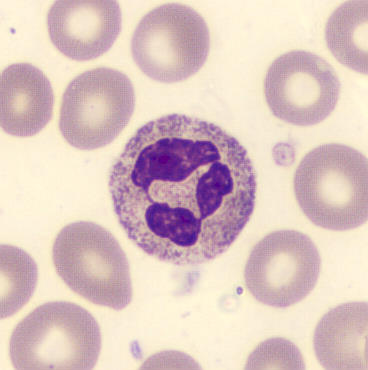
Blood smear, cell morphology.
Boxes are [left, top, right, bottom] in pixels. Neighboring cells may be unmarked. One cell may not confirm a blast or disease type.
[105, 112, 258, 268]: neutrophil